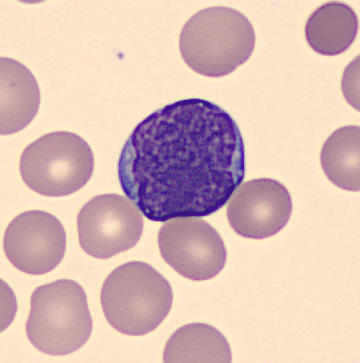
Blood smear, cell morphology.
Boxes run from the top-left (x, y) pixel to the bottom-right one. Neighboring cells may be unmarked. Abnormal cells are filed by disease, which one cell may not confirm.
Lymphoblast: (116, 96) to (247, 222)